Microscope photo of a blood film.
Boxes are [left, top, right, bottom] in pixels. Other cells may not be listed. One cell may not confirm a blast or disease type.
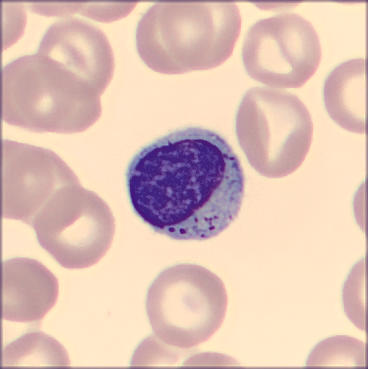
Large granular lymphocyte: [124, 123, 246, 241]